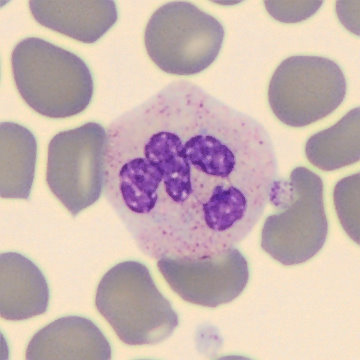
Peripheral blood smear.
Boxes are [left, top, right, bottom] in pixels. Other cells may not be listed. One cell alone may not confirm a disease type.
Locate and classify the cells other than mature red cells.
Neutrophil: [99, 80, 280, 262]